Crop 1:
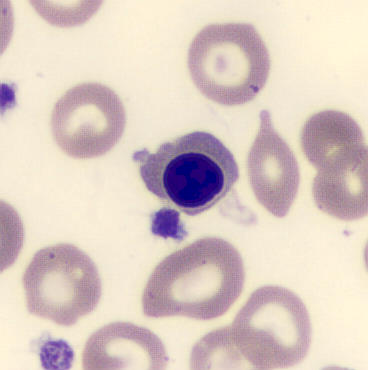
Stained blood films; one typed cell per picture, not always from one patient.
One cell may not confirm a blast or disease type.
Erythroblast.
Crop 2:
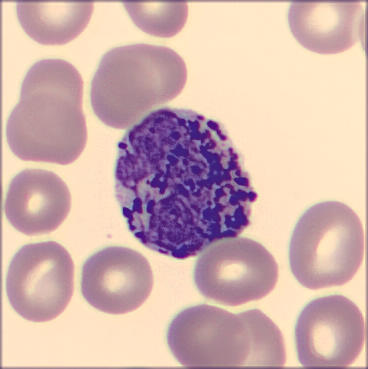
Basophil.
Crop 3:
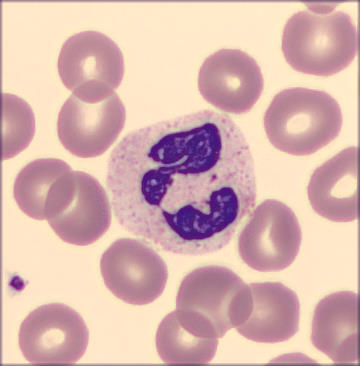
Neutrophil.
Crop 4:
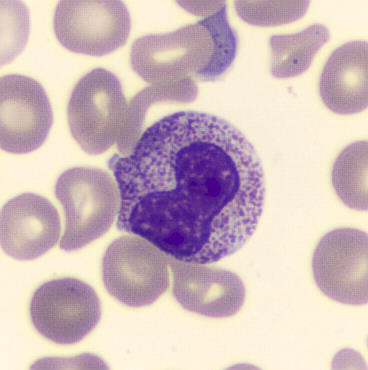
Metamyelocyte.
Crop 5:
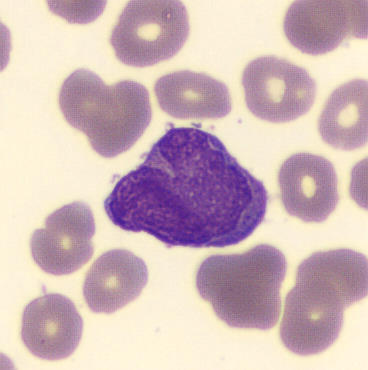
Acute promyelocytic leukemia (AML-M3) cell.
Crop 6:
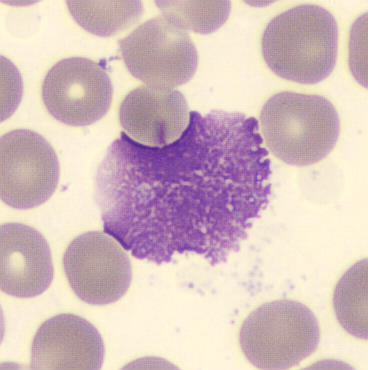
Lysed cell.
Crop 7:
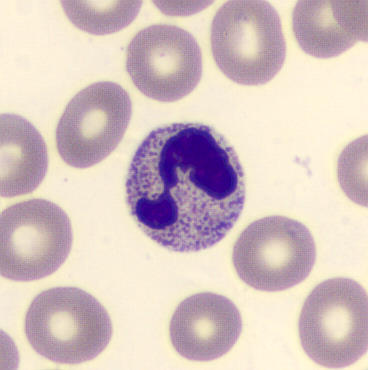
Neutrophil.
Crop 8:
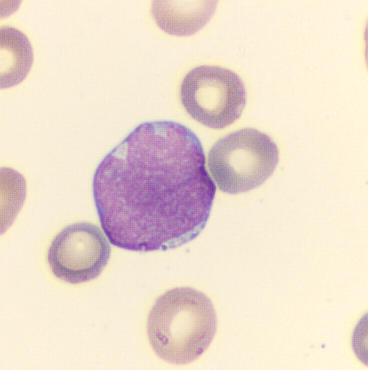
Lymphoblast.